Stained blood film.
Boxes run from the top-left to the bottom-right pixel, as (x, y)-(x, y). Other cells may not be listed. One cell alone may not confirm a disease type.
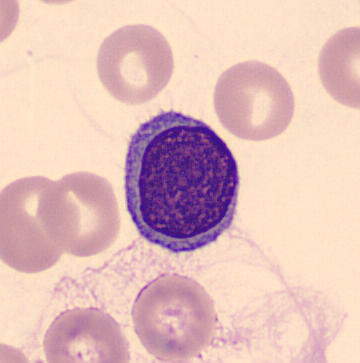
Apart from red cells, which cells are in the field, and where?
Marginal zone lymphoma cell: (123, 108)-(240, 254)